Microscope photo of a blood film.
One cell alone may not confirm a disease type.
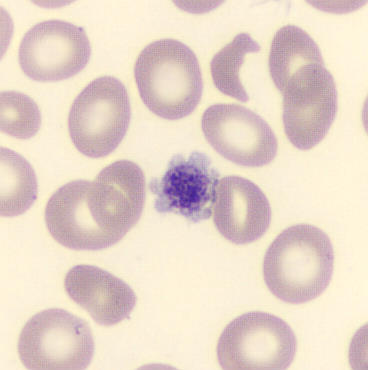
The cell is a giant platelet.